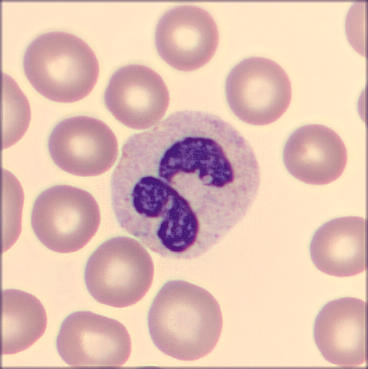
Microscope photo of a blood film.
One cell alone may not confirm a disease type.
This is a neutrophil.